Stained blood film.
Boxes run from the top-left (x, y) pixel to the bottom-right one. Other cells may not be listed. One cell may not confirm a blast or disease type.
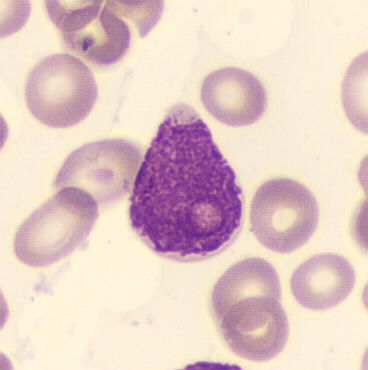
(126, 103) to (247, 266): lymphoblast